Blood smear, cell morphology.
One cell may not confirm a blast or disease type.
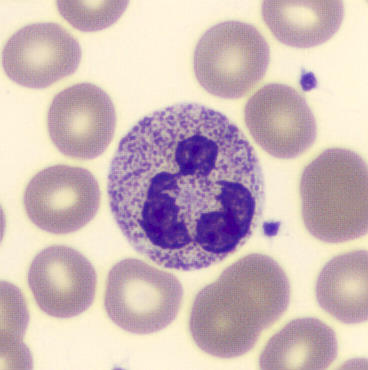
The cell is a neutrophil.